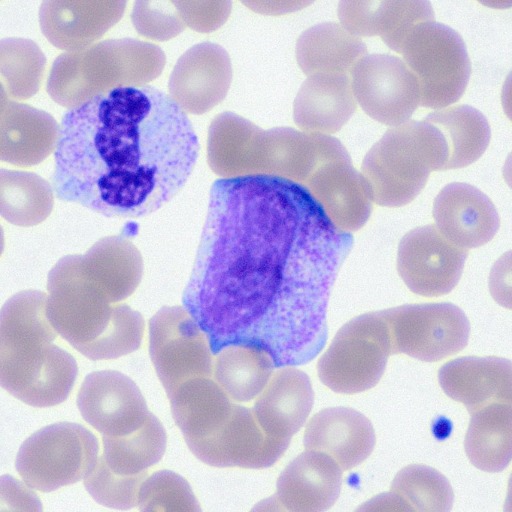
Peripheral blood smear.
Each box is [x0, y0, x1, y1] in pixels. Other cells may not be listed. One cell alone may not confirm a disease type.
Promyelocyte: [179, 170, 353, 372]